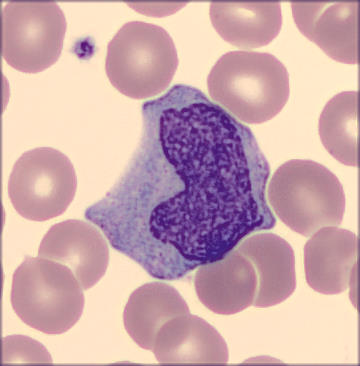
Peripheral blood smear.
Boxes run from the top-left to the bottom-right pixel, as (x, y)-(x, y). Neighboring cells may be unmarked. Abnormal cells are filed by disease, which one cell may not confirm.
Monocyte: (87, 82)-(270, 281)